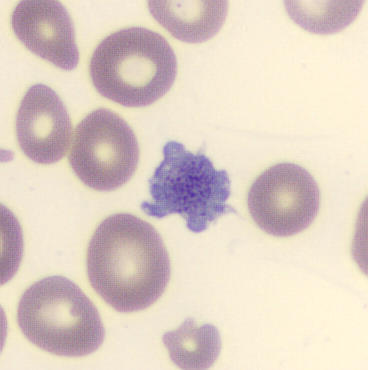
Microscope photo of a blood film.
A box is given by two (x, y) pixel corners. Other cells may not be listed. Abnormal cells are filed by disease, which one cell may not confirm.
(142, 139)-(231, 233): giant platelet